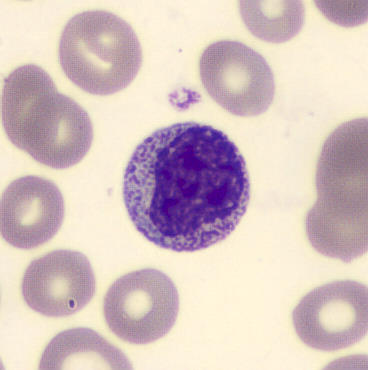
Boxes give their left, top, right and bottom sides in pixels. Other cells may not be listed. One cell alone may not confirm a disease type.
Stained blood film.
Myelocyte: left=120, top=119, right=254, bottom=256